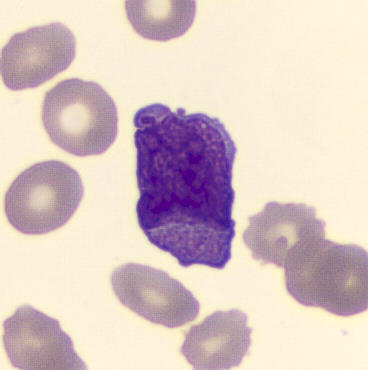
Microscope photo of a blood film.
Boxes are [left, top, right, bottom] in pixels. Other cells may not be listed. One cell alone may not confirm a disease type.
Acute promyelocytic leukemia (AML-M3) cell: [131, 103, 240, 270]